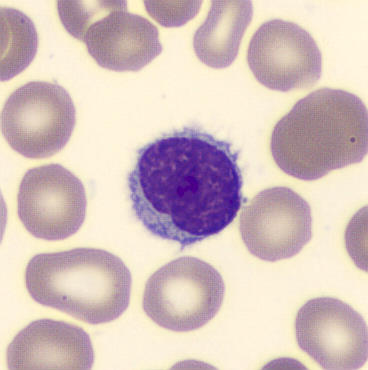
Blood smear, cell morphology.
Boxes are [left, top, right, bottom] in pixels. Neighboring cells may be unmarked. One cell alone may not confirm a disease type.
Lymphocyte: [126, 124, 244, 246]